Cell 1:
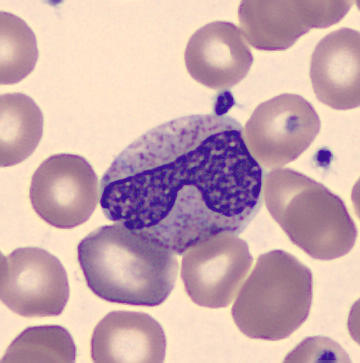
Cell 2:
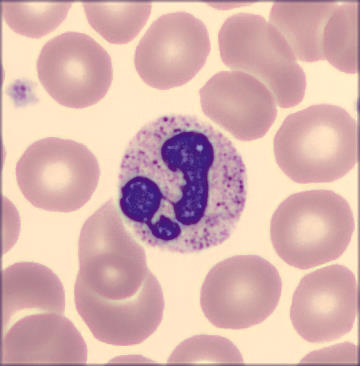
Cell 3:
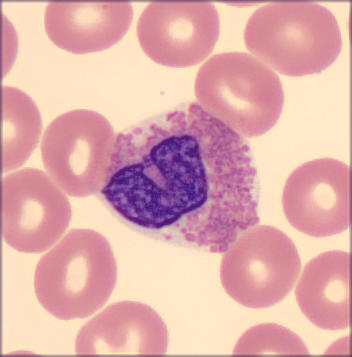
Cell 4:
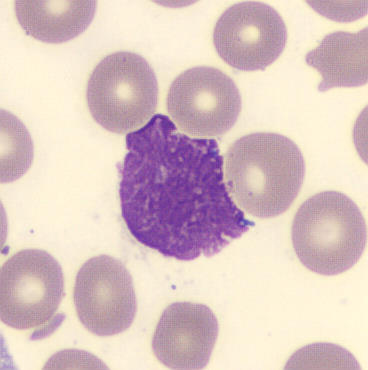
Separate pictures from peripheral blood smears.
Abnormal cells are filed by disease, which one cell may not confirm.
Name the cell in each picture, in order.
Cell 1: metamyelocyte
Cell 2: neutrophil
Cell 3: eosinophil
Cell 4: lysed cell